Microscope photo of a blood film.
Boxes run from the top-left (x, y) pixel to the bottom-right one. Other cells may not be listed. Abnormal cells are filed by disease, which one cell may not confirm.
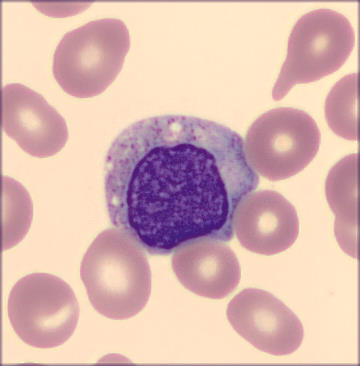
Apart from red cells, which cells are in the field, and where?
Myelocyte: (101, 114) to (256, 258)